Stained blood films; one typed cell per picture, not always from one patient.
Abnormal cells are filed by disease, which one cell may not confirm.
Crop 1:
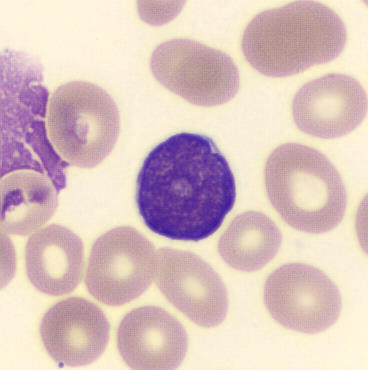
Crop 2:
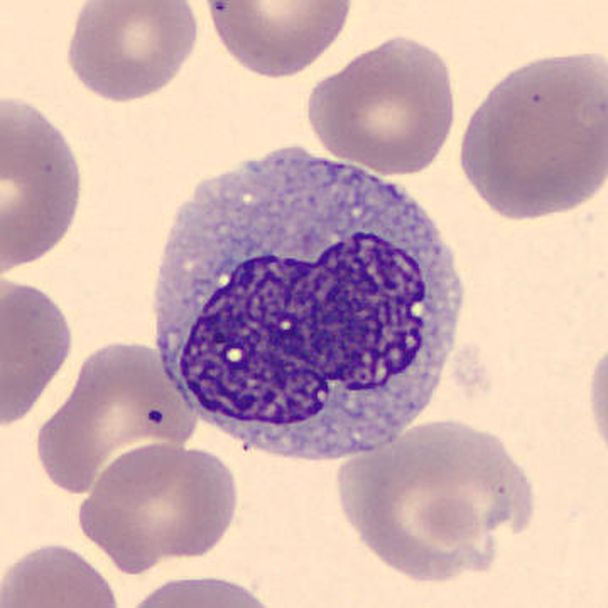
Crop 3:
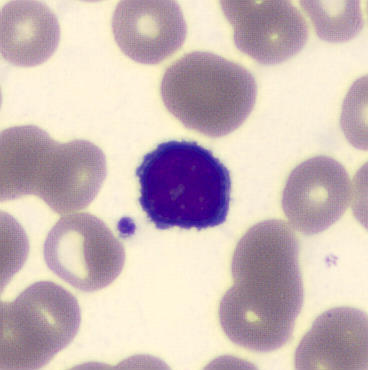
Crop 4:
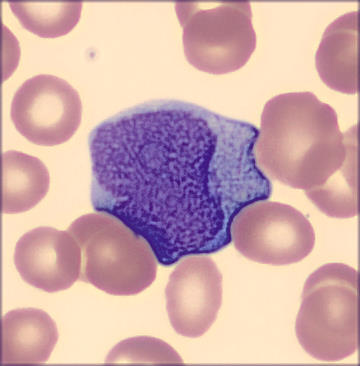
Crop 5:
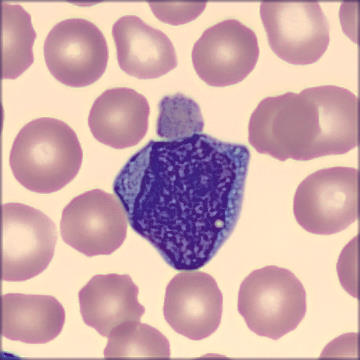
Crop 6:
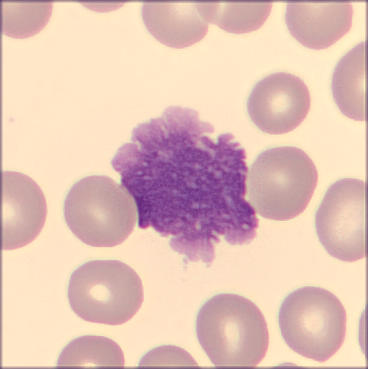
Crop 1: mantle cell lymphoma cell
Crop 2: monoblast
Crop 3: lymphocyte
Crop 4: myeloblast
Crop 5: lymphoblast
Crop 6: lysed cell